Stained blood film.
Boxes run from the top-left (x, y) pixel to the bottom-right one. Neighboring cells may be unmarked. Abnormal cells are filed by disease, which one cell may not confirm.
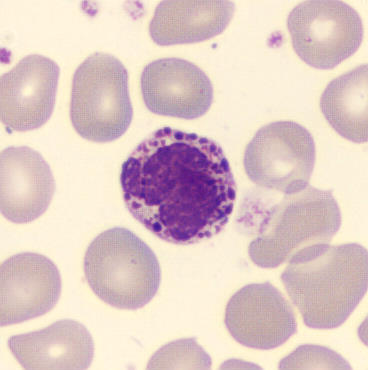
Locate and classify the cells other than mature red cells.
Basophil: (117, 123) to (238, 248)